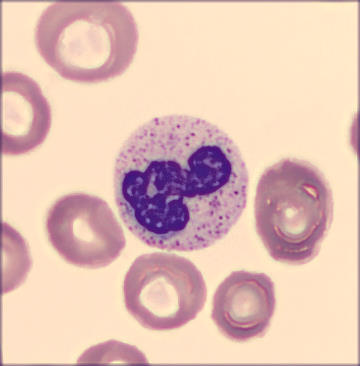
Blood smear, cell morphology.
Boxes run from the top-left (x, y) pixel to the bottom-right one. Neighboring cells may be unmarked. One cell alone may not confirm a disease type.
Neutrophil: (112, 114) to (250, 254)